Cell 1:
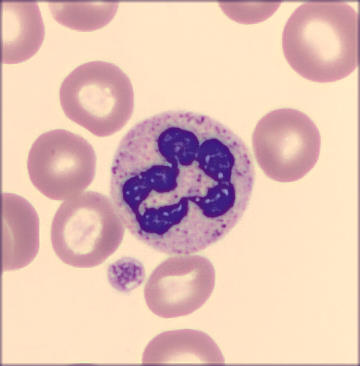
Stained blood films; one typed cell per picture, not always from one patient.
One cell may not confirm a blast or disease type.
Neutrophil.
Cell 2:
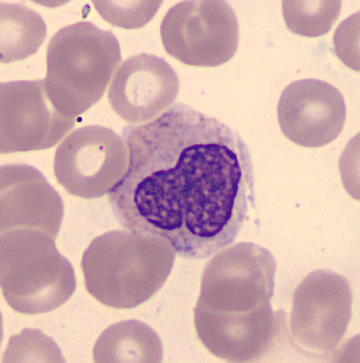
Metamyelocyte.
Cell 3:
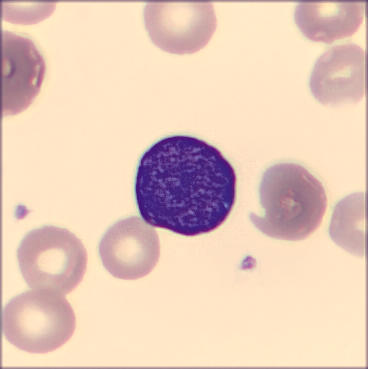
Lymphoblast.
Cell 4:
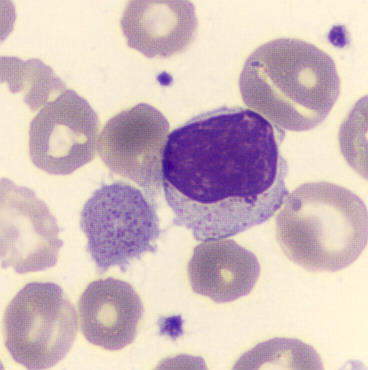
Large granular lymphocyte.